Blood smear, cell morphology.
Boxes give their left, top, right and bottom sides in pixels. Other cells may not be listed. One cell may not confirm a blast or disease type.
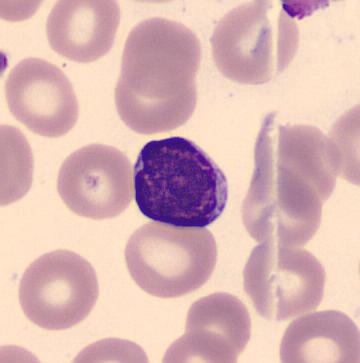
Chronic lymphocytic leukemia cell: left=130, top=134, right=228, bottom=228